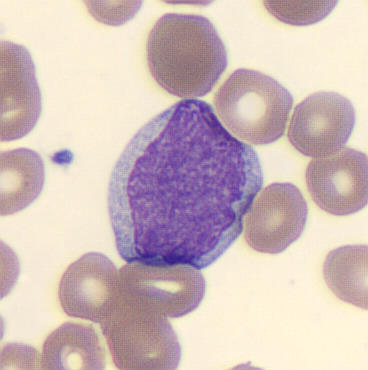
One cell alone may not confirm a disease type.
Blood smear, cell morphology.
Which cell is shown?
This is a myeloblast.